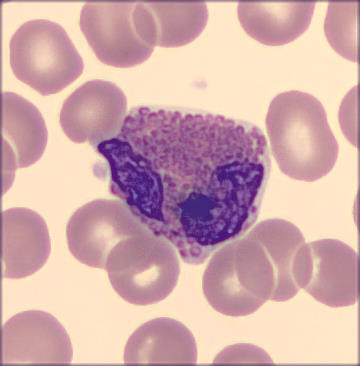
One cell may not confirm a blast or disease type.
Microscope photo of a blood film.
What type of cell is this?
This is an eosinophil.